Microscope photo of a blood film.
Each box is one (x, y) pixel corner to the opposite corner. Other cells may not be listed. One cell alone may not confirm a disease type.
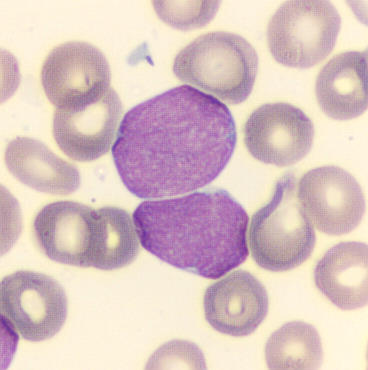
(111, 83) to (240, 202): lymphoblast
(130, 181) to (249, 281): lymphoblast